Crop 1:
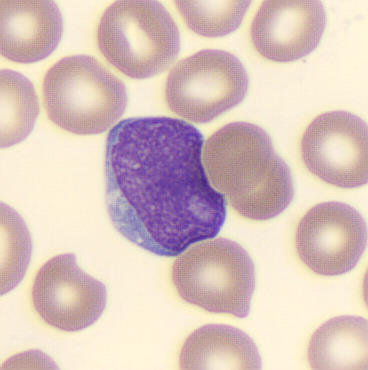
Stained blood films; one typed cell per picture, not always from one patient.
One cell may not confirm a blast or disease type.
Lymphoblast.
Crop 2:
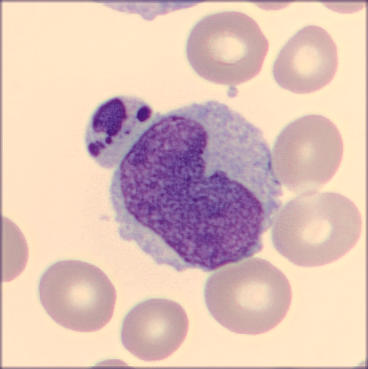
Monoblast.
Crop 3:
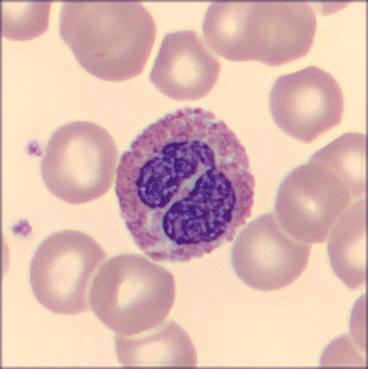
Eosinophil.
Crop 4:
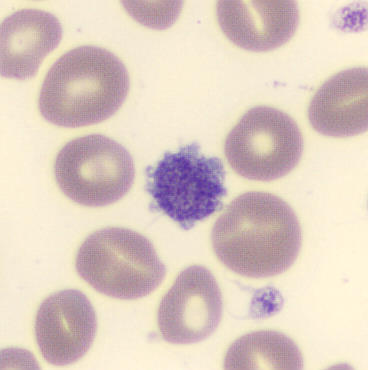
Giant platelet.